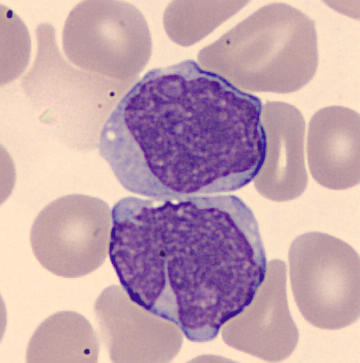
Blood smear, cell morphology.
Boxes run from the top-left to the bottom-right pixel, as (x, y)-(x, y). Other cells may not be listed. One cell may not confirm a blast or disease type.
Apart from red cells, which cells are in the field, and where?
Mantle cell lymphoma cell: (99, 59)-(263, 202)
Mantle cell lymphoma cell: (109, 185)-(267, 341)